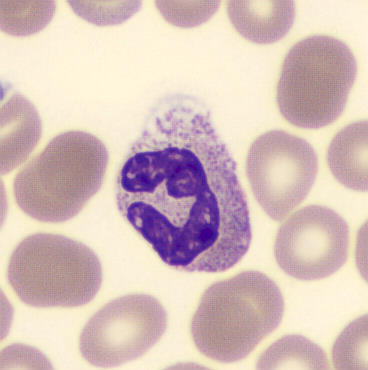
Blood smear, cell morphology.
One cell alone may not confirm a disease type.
Classified as a neutrophil.